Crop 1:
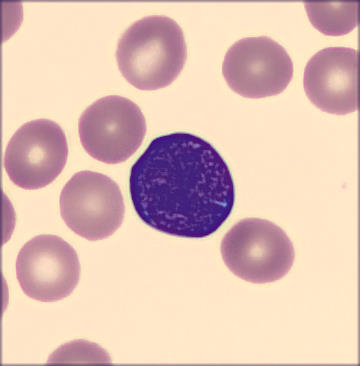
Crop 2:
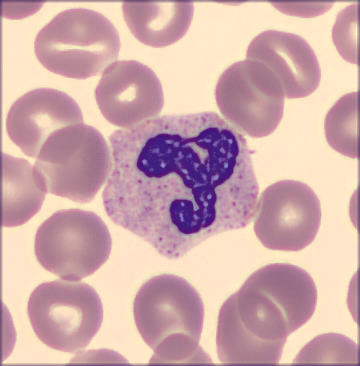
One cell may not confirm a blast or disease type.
Cells from blood smears; they may come from different patients.
Crop 1: follicular lymphoma cell
Crop 2: neutrophil